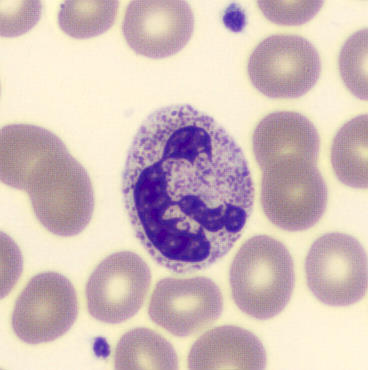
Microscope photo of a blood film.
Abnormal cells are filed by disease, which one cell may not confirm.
Classified as a neutrophil.